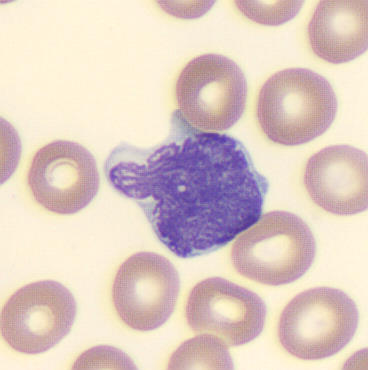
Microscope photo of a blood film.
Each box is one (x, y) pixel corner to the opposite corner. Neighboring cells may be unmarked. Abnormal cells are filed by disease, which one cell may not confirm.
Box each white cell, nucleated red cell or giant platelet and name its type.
Undifferentiated blast: (106, 119) to (269, 260)